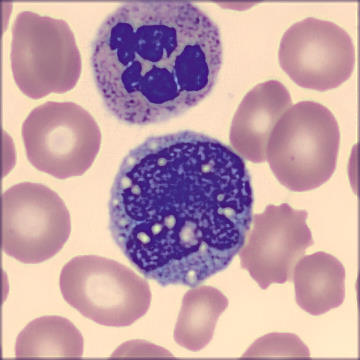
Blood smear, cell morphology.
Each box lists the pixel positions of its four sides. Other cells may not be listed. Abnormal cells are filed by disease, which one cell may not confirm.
Monocyte: left=105, top=128, right=256, bottom=288